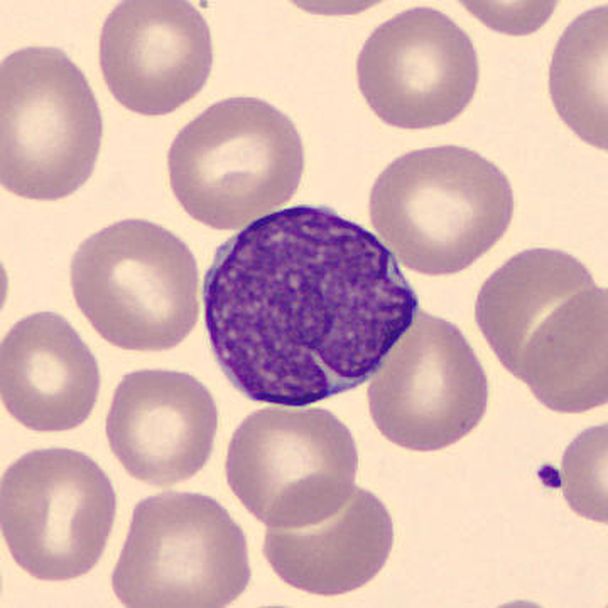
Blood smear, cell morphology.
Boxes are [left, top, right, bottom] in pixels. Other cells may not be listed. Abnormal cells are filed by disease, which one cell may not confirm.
Follicular lymphoma cell: [202, 200, 419, 409]